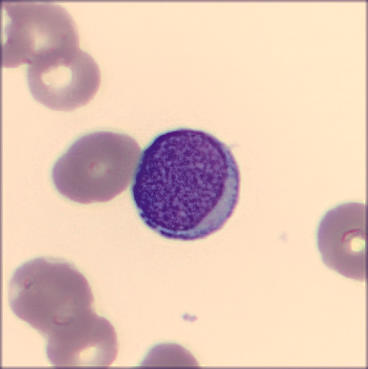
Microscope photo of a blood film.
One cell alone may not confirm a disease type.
Classified as a lymphocyte.